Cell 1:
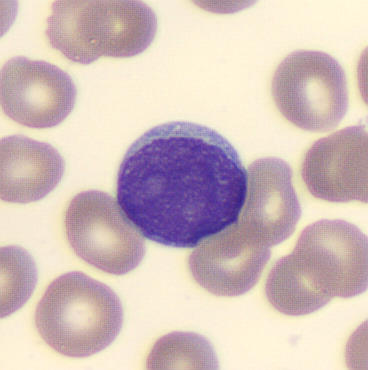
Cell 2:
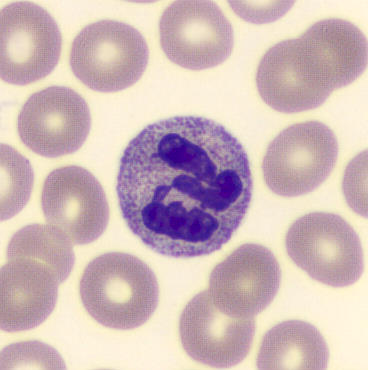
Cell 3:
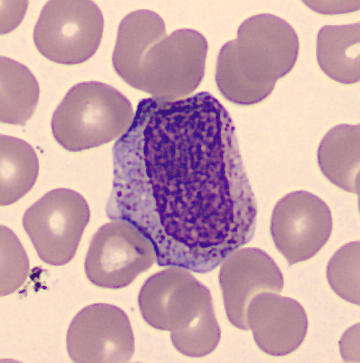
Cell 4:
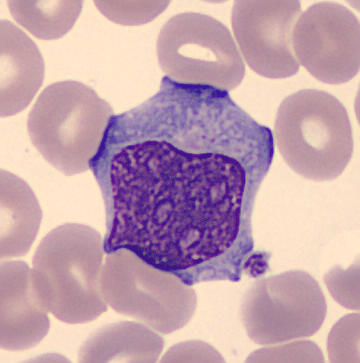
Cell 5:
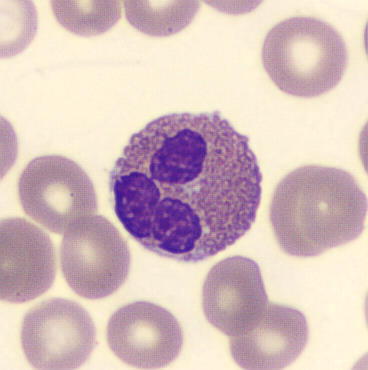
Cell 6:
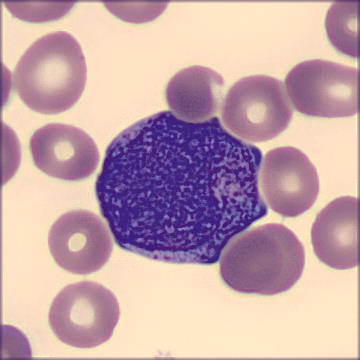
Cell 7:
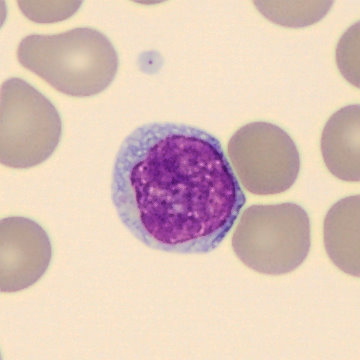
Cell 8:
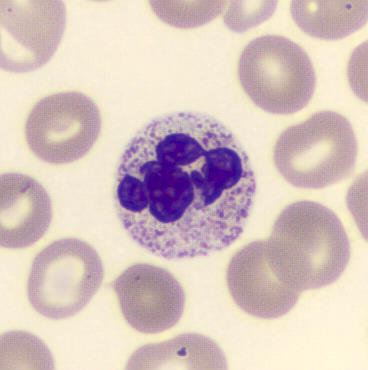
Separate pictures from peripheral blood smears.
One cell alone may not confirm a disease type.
Cell 1: undifferentiated blast
Cell 2: neutrophil
Cell 3: myelocyte
Cell 4: hyperbasophilic/activated lymphocyte
Cell 5: eosinophil
Cell 6: acute promyelocytic leukemia (AML-M3) cell
Cell 7: chronic lymphocytic leukemia cell
Cell 8: neutrophil